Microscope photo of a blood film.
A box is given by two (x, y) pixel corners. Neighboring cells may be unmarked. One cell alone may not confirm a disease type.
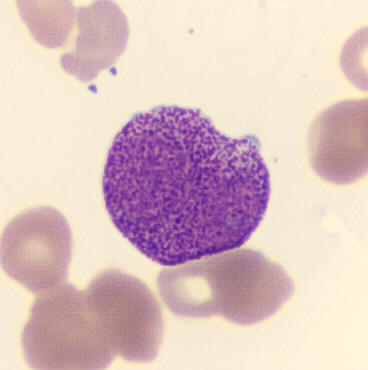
(97, 100)-(274, 266): acute promyelocytic leukemia (AML-M3) cell